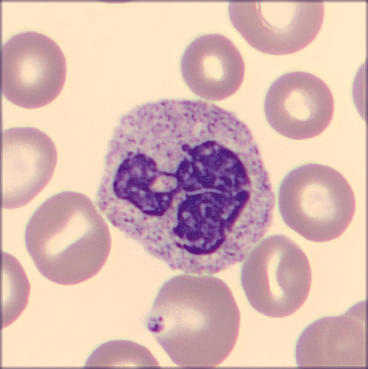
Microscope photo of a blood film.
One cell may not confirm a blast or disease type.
Cell type: neutrophil.